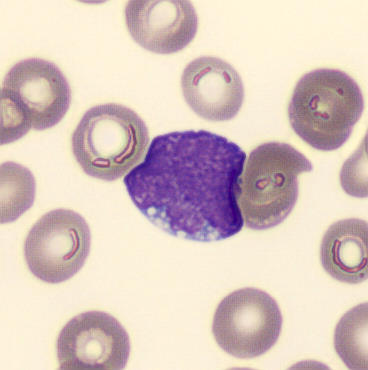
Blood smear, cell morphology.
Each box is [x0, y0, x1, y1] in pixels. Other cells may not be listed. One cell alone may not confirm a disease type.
Lymphoblast: [124, 126, 249, 246]